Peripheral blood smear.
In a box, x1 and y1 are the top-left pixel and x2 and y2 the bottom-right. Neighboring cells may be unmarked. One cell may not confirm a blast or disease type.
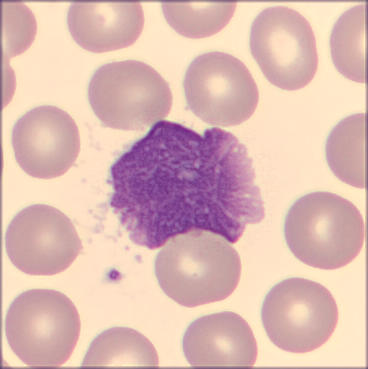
x1=105 y1=119 x2=262 y2=253: lysed cell